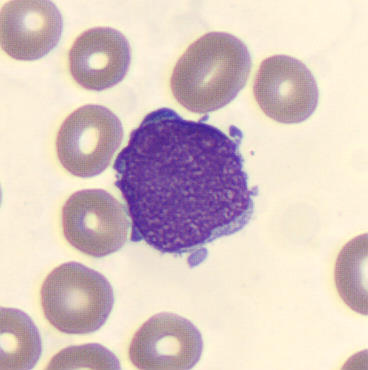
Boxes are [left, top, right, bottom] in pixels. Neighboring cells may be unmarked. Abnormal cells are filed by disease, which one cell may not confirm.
Microscope photo of a blood film.
Undifferentiated blast: [112, 105, 257, 260]